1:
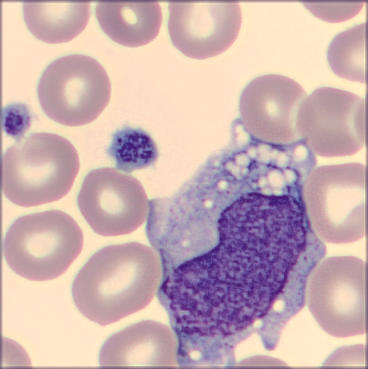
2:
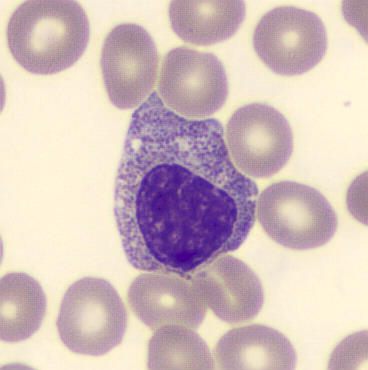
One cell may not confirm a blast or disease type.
Separate pictures from peripheral blood smears.
1: monocyte
2: myelocyte